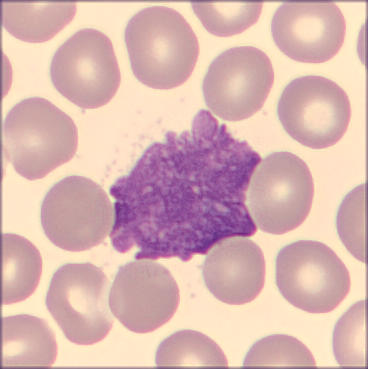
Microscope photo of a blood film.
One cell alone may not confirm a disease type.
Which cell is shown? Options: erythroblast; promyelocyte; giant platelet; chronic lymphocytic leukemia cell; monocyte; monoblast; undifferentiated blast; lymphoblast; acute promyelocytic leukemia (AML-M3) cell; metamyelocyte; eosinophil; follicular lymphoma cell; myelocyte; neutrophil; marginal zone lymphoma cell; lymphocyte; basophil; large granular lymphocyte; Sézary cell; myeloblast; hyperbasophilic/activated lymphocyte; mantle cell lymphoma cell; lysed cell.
The cell is a lysed cell.